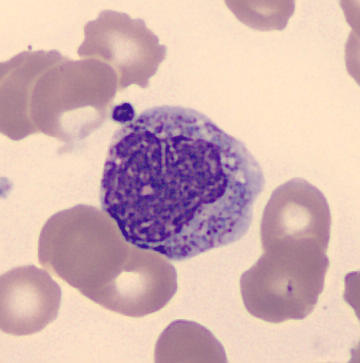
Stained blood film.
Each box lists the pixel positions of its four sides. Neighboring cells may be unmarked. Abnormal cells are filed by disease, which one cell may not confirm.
Myelocyte: left=98, top=104, right=263, bottom=261